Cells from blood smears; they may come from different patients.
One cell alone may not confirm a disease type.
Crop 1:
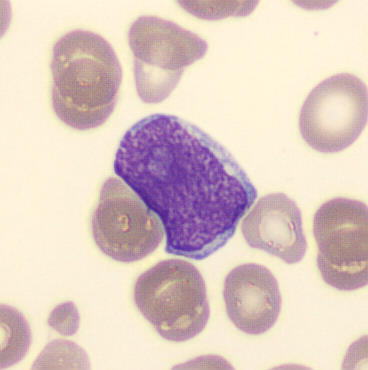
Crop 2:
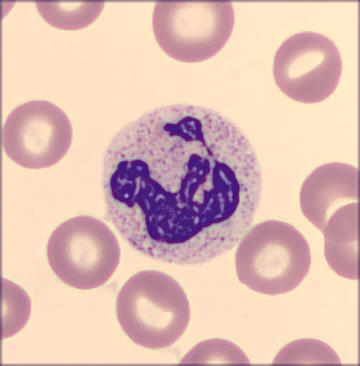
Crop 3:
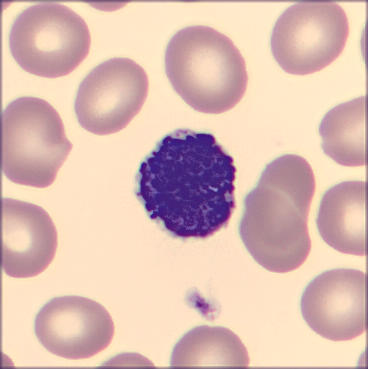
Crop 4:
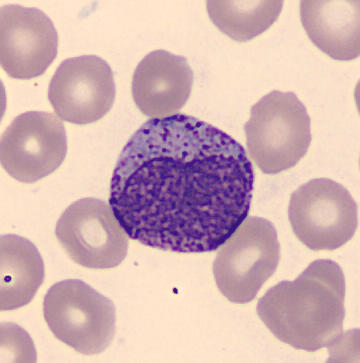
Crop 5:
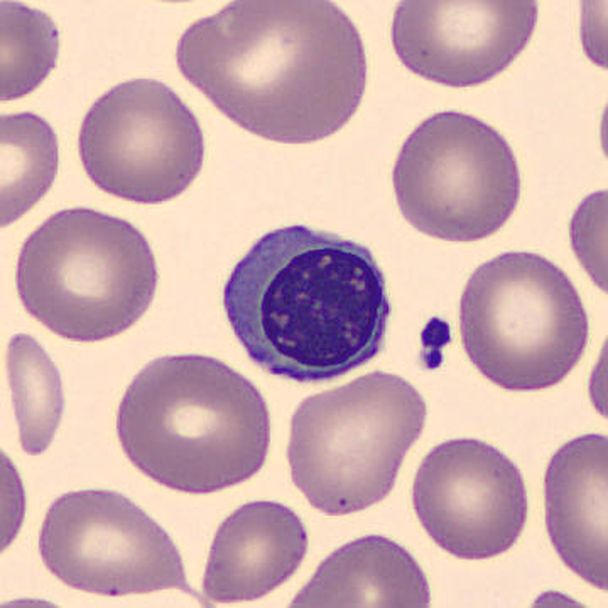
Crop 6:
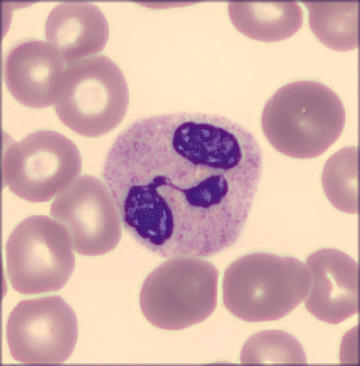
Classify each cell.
Crop 1: undifferentiated blast
Crop 2: neutrophil
Crop 3: basophil
Crop 4: large granular lymphocyte
Crop 5: erythroblast
Crop 6: neutrophil